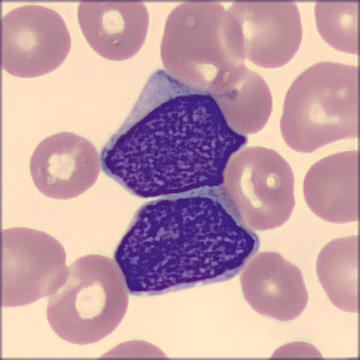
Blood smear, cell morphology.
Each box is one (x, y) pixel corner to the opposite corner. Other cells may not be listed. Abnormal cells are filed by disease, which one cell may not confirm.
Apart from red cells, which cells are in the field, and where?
Undifferentiated blast: (98, 68) to (244, 199)
Undifferentiated blast: (114, 188) to (258, 296)